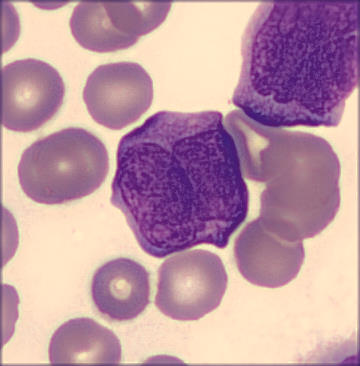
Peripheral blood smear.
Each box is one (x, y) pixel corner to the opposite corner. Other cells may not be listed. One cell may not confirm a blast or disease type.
Acute promyelocytic leukemia (AML-M3) cell: (110, 106) to (249, 258)
Acute promyelocytic leukemia (AML-M3) cell: (233, 0) to (358, 130)